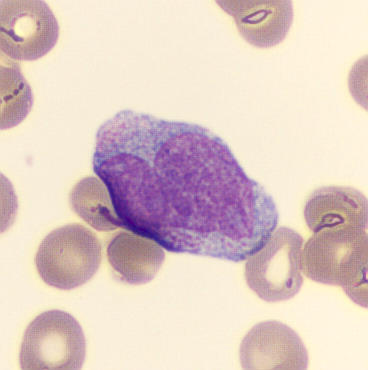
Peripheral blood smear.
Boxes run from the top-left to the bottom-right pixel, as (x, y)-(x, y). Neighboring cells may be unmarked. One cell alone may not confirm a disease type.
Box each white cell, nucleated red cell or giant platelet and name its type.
Acute promyelocytic leukemia (AML-M3) cell: (84, 106)-(278, 265)